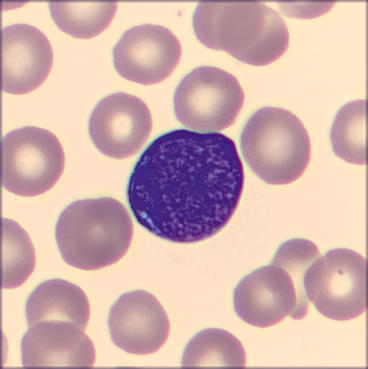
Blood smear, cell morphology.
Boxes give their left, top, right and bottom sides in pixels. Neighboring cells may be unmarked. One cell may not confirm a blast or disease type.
Lymphoblast: left=124, top=127, right=245, bottom=244